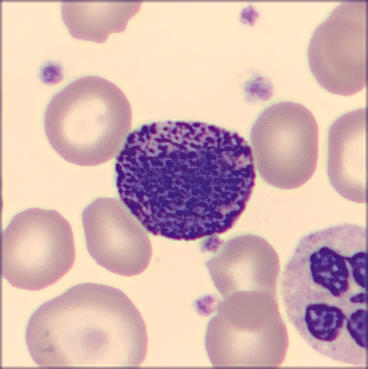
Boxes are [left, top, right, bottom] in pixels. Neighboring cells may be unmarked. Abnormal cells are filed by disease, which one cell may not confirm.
Blood smear, cell morphology.
Basophil: [114, 116, 255, 242]
Neutrophil: [277, 210, 368, 360]